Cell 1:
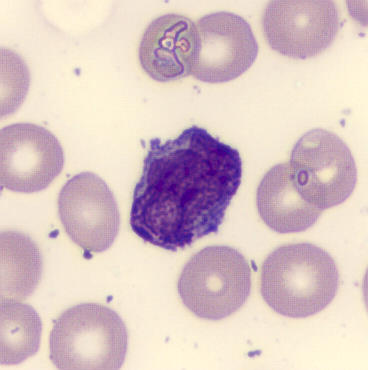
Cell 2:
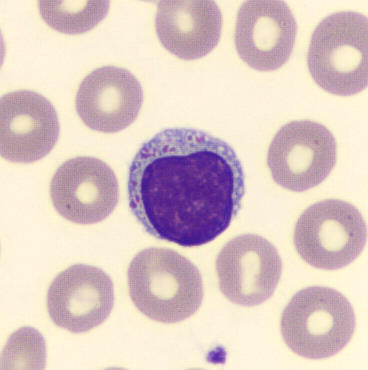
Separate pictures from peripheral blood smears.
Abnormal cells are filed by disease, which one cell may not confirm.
Cell 1: lymphoblast
Cell 2: large granular lymphocyte